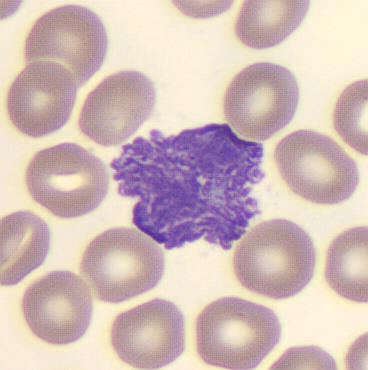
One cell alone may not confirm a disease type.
Blood smear, cell morphology.
Lysed cell.